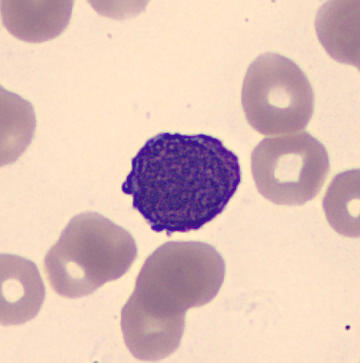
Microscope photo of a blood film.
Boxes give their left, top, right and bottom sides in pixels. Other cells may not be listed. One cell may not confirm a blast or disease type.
left=123, top=129, right=241, bottom=235: acute promyelocytic leukemia (AML-M3) cell